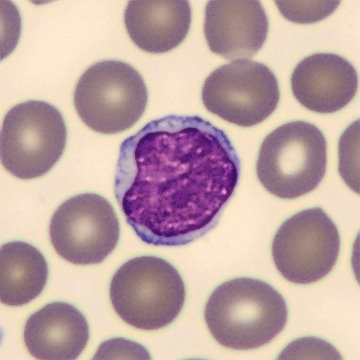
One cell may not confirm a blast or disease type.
Blood smear, cell morphology.
Follicular lymphoma cell.